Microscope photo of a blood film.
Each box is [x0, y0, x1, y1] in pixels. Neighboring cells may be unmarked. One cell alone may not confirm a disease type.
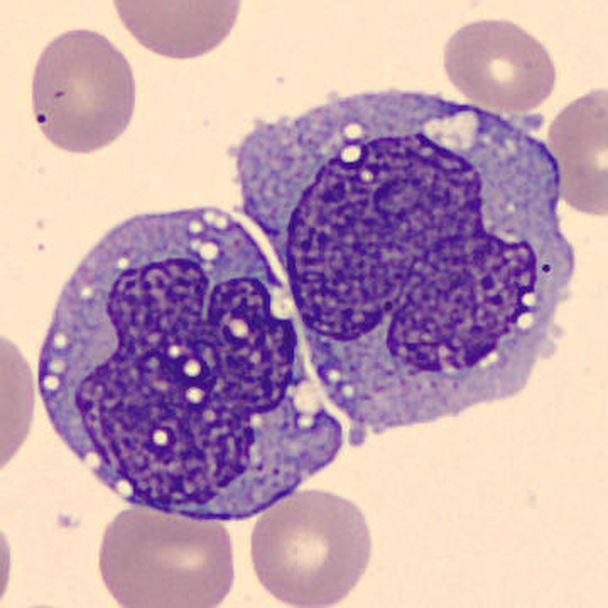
[40, 207, 343, 520]: monoblast
[230, 80, 578, 434]: monoblast